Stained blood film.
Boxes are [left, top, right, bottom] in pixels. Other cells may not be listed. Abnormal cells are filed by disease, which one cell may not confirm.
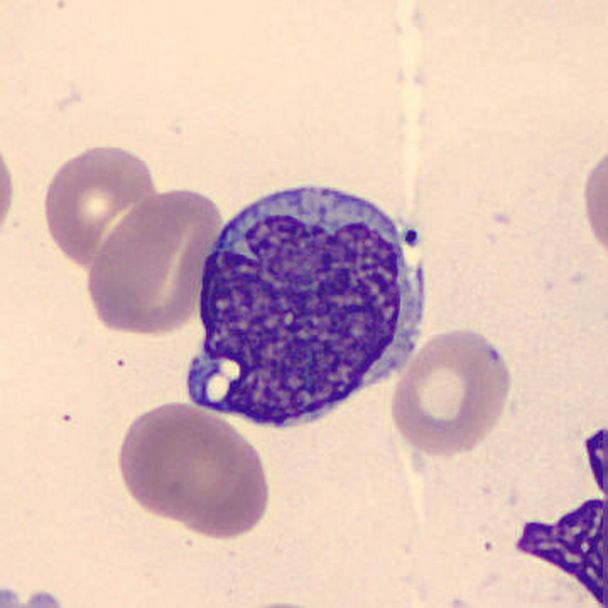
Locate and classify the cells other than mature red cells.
Monoblast: [190, 180, 425, 427]
Lysed cell: [517, 484, 608, 605]